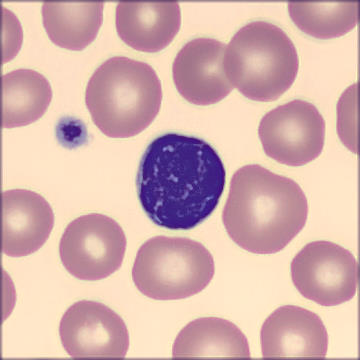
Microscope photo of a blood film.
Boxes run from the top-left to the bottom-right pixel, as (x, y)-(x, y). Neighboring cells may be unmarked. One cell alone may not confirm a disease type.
Chronic lymphocytic leukemia cell: (134, 130)-(226, 231)